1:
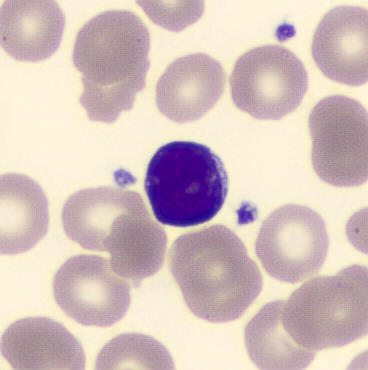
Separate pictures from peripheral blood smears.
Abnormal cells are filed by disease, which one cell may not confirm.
Chronic lymphocytic leukemia cell.
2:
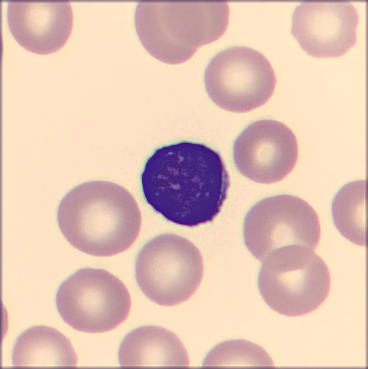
Lymphoblast.
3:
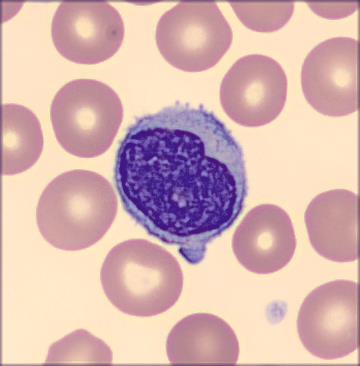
Marginal zone lymphoma cell.
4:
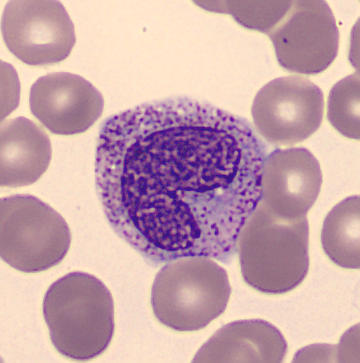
Metamyelocyte.